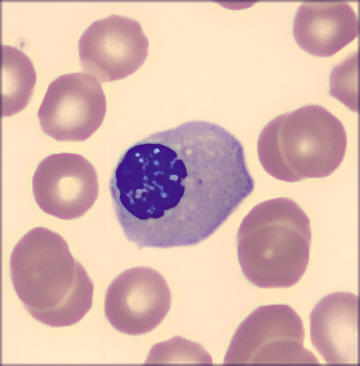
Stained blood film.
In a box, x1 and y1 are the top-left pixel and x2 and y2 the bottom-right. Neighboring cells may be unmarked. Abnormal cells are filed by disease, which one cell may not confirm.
x1=108 y1=119 x2=253 y2=251: erythroblast